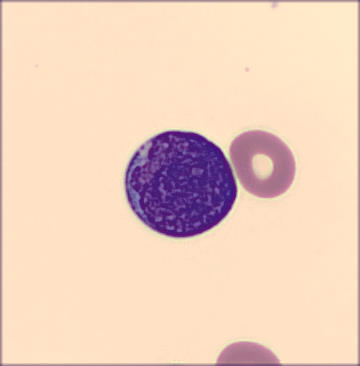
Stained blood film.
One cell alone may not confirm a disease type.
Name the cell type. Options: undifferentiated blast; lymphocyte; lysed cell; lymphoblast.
The cell is a lymphoblast.